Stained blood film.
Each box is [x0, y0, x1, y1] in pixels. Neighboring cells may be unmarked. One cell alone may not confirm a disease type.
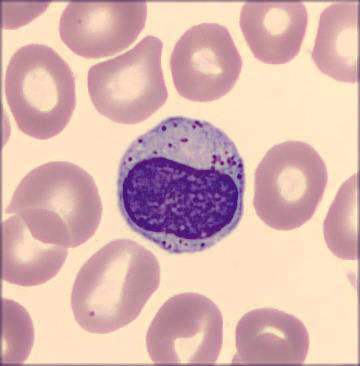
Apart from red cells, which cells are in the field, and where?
Large granular lymphocyte: [114, 114, 248, 257]